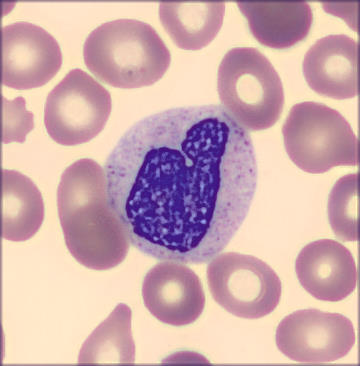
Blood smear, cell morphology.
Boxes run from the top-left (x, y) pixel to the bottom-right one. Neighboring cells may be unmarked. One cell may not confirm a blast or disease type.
(103, 104) to (259, 264): metamyelocyte